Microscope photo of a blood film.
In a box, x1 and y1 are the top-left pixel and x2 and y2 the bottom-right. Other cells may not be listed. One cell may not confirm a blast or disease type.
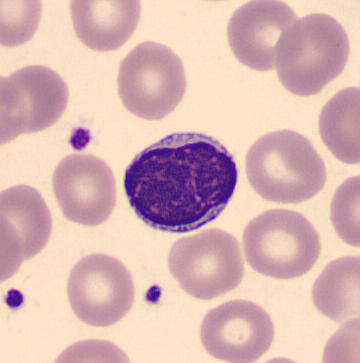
x1=123 y1=130 x2=238 y2=235: chronic lymphocytic leukemia cell